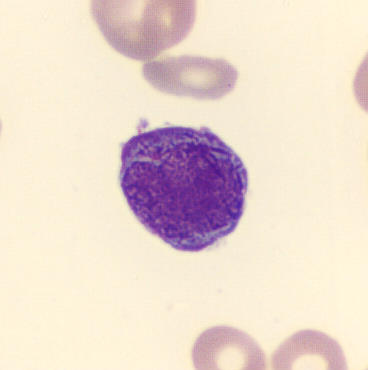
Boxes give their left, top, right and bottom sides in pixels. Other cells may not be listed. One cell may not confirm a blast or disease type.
Microscope photo of a blood film.
left=115, top=121, right=253, bottom=255: acute promyelocytic leukemia (AML-M3) cell